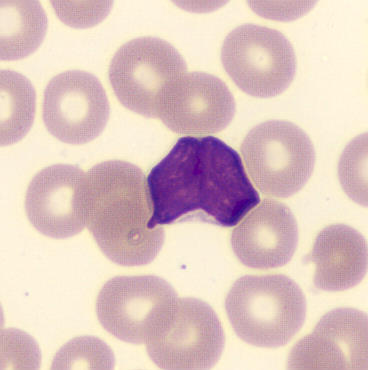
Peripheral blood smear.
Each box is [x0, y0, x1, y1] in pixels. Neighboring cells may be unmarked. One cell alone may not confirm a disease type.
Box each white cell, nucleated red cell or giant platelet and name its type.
Follicular lymphoma cell: [145, 135, 258, 228]